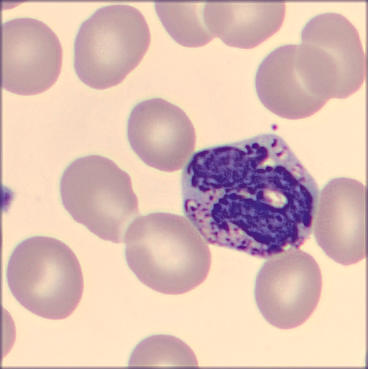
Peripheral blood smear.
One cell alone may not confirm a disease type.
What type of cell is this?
This is a basophil.